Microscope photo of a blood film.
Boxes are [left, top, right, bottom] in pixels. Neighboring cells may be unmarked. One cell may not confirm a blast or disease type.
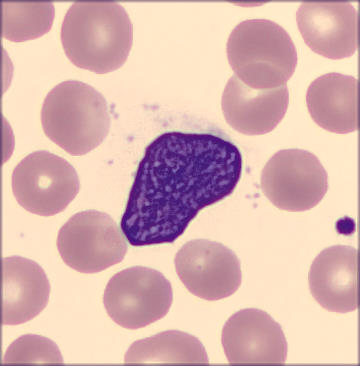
[121, 105, 243, 249]: lysed cell